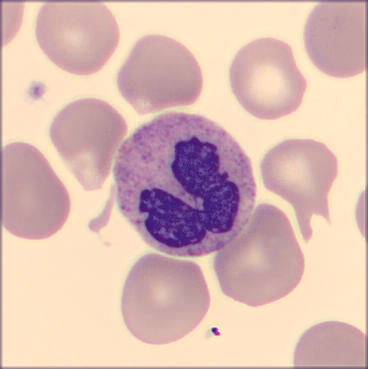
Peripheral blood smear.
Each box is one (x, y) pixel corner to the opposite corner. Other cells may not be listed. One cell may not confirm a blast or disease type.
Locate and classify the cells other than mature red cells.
Neutrophil: (113, 111) to (256, 260)